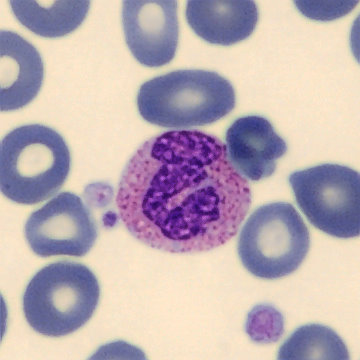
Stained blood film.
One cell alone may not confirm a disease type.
This is a neutrophil.